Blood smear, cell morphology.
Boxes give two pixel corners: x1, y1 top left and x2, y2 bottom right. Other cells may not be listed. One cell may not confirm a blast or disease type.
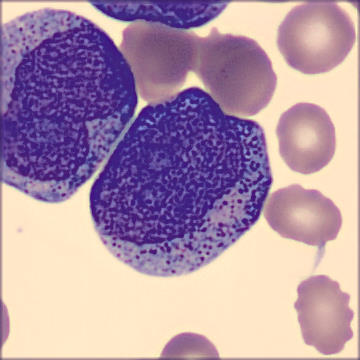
Acute promyelocytic leukemia (AML-M3) cell: x1=4 y1=7 x2=120 y2=223
Acute promyelocytic leukemia (AML-M3) cell: x1=87 y1=85 x2=274 y2=278